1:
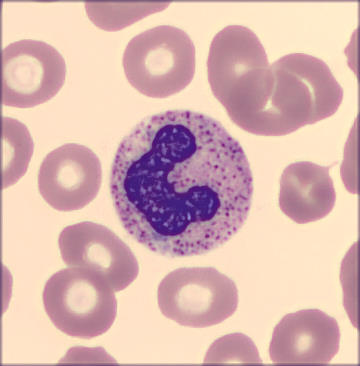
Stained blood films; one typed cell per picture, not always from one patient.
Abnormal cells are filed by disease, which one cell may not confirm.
Neutrophil.
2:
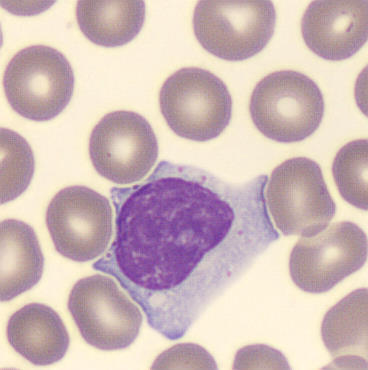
Large granular lymphocyte.
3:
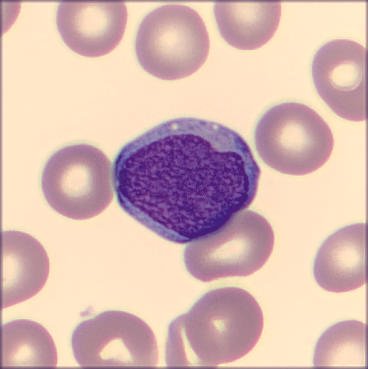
Undifferentiated blast.
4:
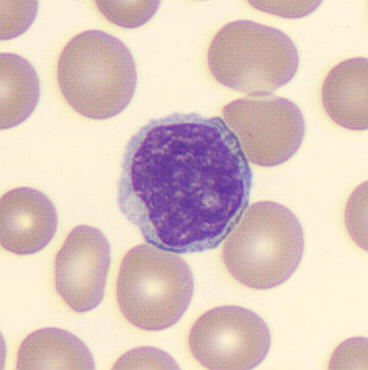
Mantle cell lymphoma cell.